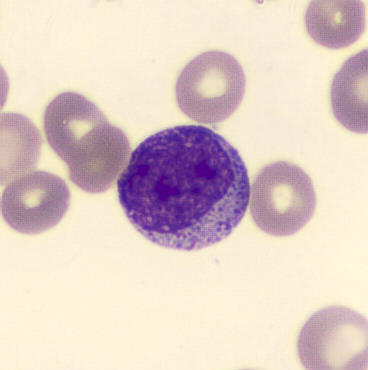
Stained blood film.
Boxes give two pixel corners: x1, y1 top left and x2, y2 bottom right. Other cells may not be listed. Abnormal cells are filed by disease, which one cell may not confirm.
x1=115 y1=122 x2=253 y2=254: myelocyte